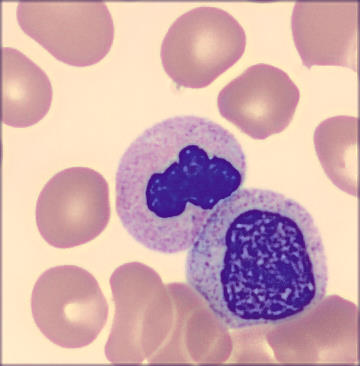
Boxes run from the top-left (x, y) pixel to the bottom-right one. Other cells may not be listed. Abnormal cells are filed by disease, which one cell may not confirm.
Blood smear, cell morphology.
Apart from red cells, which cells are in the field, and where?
Neutrophil: (112, 115) to (248, 256)
Myelocyte: (184, 187) to (328, 330)